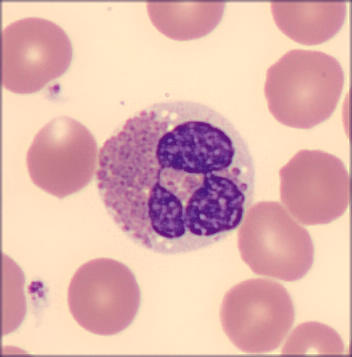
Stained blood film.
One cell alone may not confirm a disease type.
Eosinophil.